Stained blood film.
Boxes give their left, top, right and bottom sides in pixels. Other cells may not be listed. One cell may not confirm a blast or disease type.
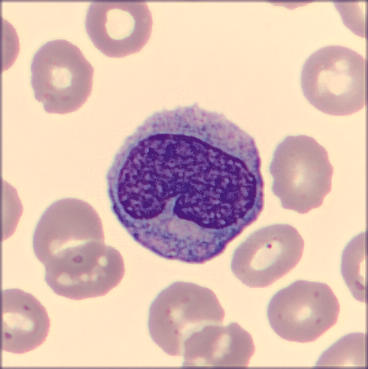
Monocyte: left=105, top=104, right=266, bottom=266